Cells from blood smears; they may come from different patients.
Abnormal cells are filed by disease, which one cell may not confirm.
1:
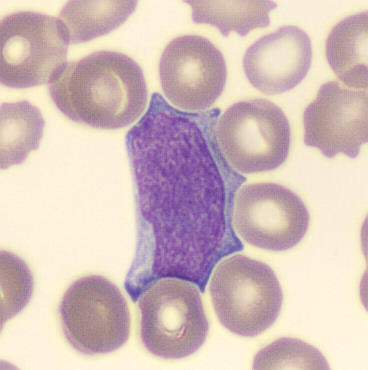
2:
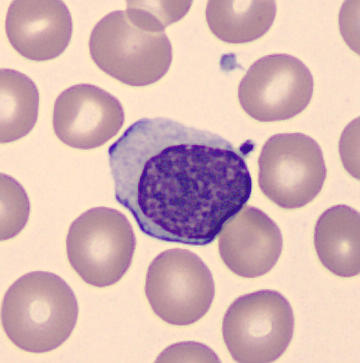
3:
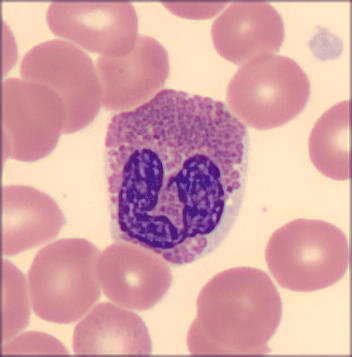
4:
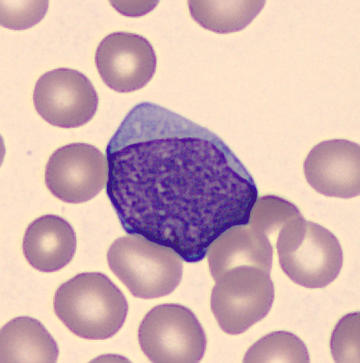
1: undifferentiated blast
2: chronic lymphocytic leukemia cell
3: eosinophil
4: lymphoblast